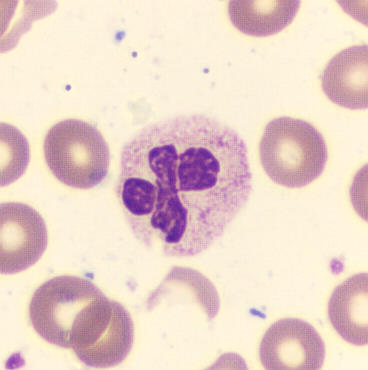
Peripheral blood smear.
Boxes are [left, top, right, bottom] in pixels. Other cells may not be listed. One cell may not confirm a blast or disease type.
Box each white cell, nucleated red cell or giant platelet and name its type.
Neutrophil: [114, 111, 254, 261]